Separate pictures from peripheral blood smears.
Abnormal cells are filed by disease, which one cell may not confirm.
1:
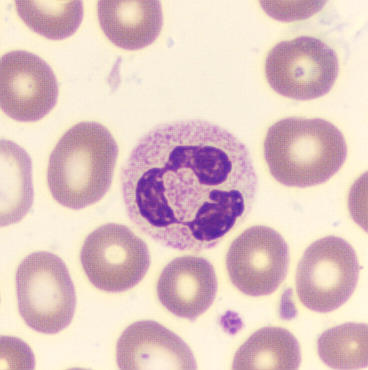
Neutrophil.
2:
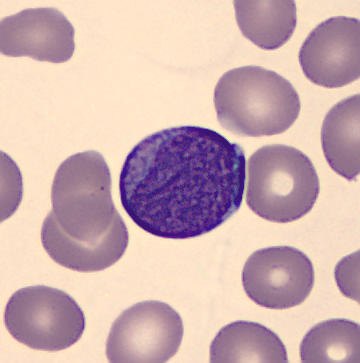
Myeloblast.
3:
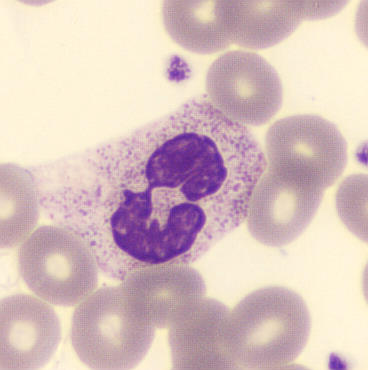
Neutrophil.
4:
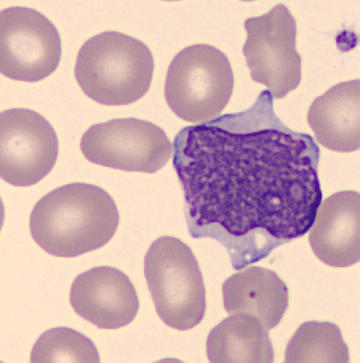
Mantle cell lymphoma cell.
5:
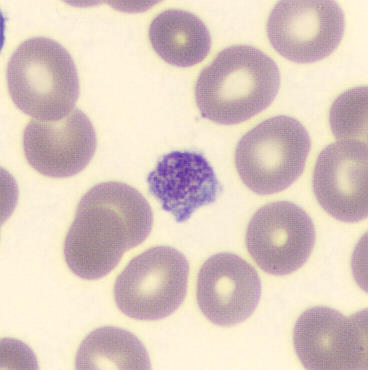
Giant platelet.
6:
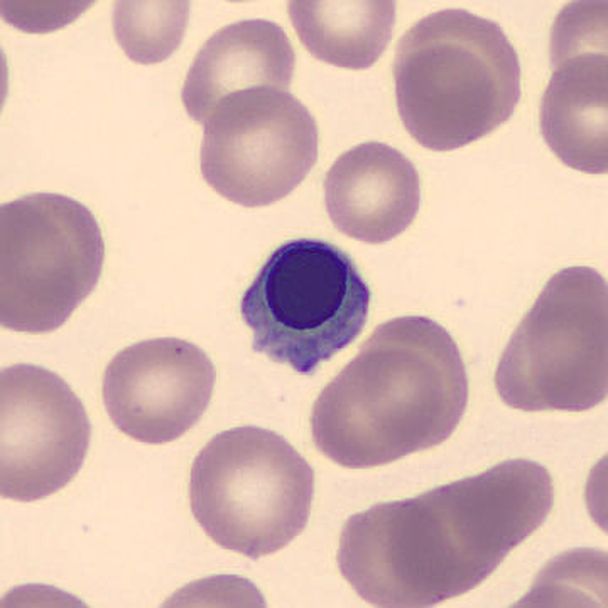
Erythroblast.